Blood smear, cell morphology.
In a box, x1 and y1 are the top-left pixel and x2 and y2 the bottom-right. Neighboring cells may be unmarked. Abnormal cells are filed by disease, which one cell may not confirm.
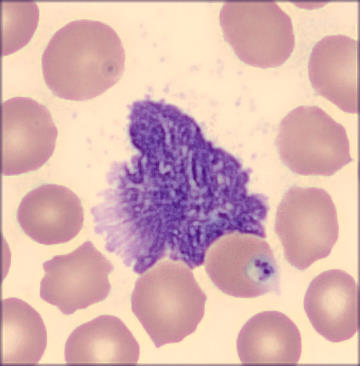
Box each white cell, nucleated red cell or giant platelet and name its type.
Lysed cell: x1=90 y1=97 x2=264 y2=275